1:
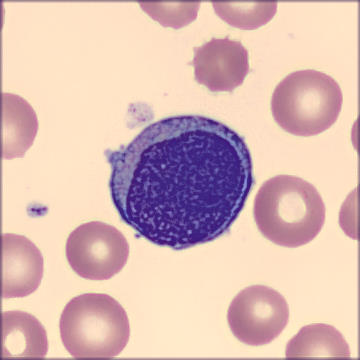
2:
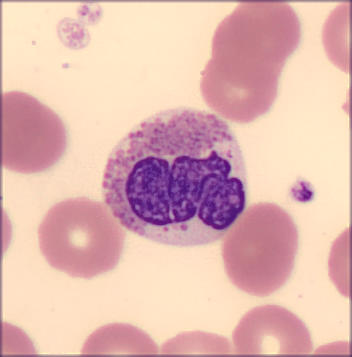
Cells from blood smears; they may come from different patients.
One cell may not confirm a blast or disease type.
1: acute promyelocytic leukemia (AML-M3) cell
2: eosinophil